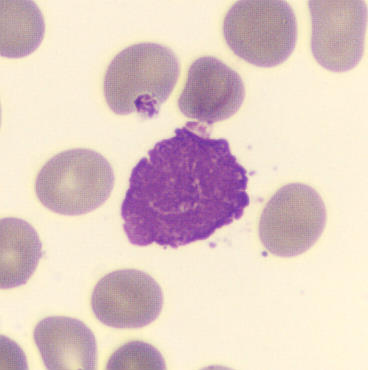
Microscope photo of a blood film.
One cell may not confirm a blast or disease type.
Lysed cell.